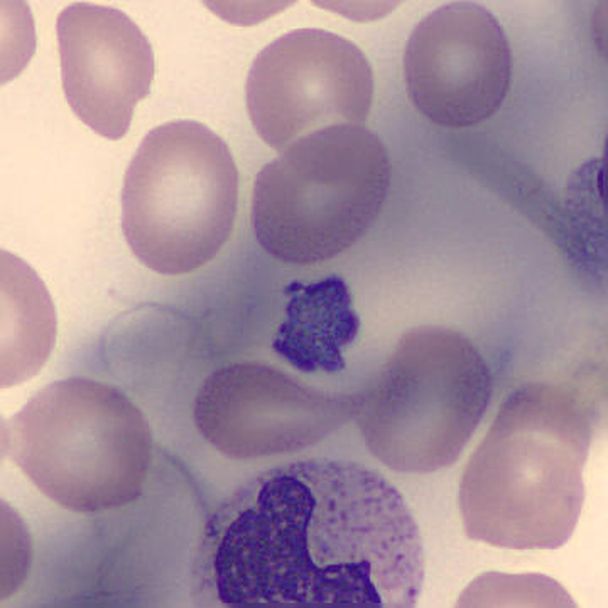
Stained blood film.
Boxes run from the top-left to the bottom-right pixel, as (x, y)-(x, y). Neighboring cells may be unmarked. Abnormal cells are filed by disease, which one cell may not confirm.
(190, 458)-(426, 606): neutrophil